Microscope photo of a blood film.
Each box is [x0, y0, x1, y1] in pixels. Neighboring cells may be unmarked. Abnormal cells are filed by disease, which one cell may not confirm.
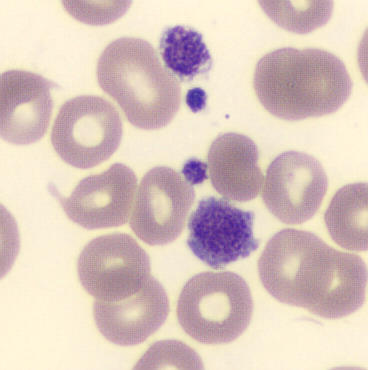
Giant platelet: [185, 197, 260, 268]